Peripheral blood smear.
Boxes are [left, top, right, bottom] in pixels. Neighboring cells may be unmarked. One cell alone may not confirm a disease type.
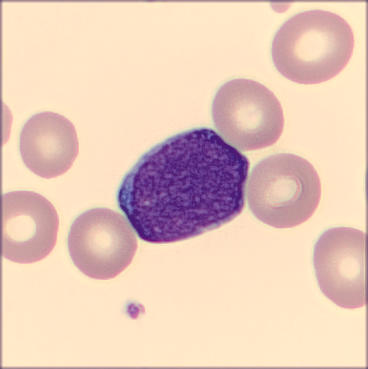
Lymphoblast: [117, 124, 249, 245]